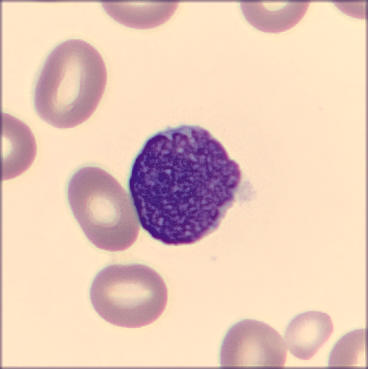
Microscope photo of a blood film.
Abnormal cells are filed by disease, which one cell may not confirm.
Lymphoblast.